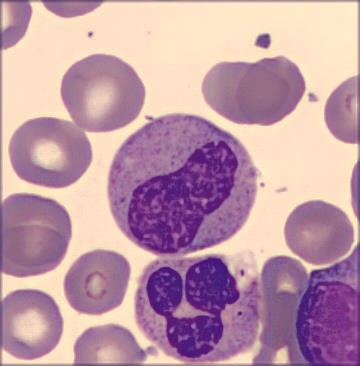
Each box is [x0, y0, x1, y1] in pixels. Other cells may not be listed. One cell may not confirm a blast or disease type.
Peripheral blood smear.
[105, 113, 259, 258]: myelocyte
[108, 263, 260, 366]: neutrophil